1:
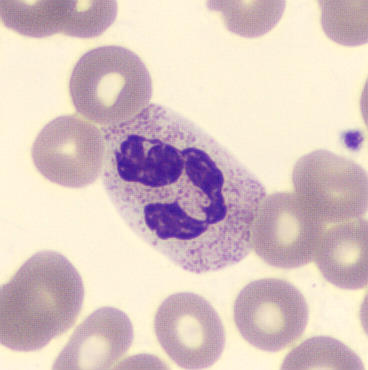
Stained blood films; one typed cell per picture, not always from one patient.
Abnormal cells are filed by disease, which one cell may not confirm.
Neutrophil.
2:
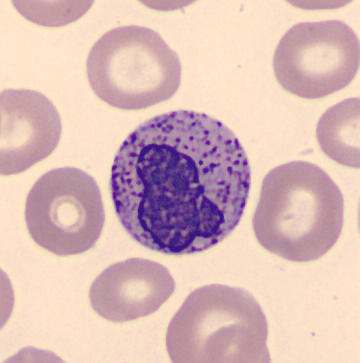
Metamyelocyte.
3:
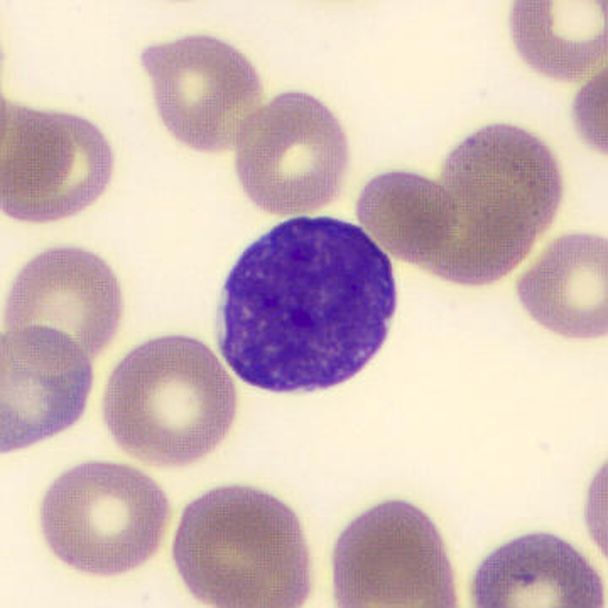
Undifferentiated blast.
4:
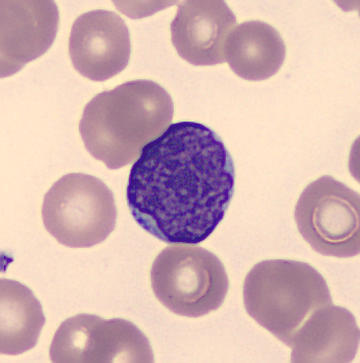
Lymphoblast.